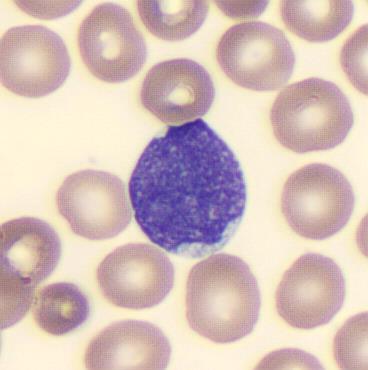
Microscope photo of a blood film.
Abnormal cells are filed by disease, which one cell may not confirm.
This is an undifferentiated blast.